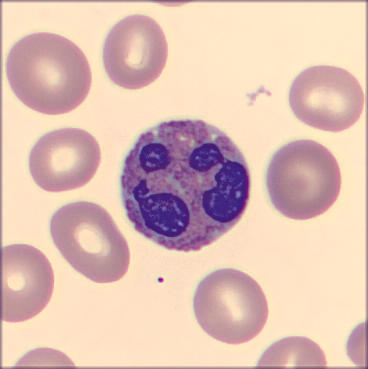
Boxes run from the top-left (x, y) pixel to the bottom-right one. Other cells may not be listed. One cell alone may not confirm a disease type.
Peripheral blood smear.
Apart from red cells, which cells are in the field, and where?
Eosinophil: (117, 115) to (252, 256)